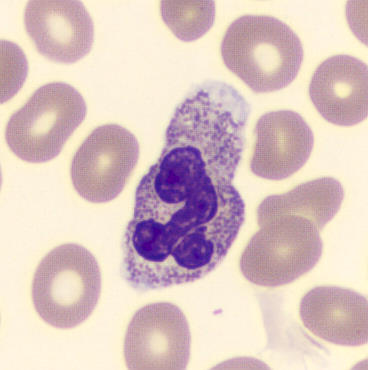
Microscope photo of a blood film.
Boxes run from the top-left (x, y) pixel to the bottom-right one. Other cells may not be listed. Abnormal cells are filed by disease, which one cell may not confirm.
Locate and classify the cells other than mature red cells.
Neutrophil: (123, 81) to (250, 294)